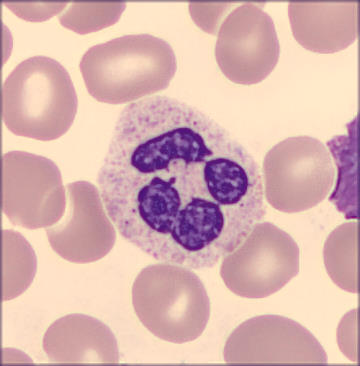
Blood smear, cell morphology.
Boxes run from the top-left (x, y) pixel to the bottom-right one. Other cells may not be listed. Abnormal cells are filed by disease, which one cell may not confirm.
Neutrophil: (95, 96) to (266, 272)